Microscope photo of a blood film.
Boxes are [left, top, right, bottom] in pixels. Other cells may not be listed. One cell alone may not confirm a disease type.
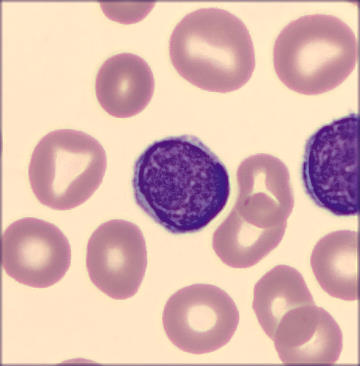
[131, 134, 231, 235]: chronic lymphocytic leukemia cell
[300, 110, 358, 217]: chronic lymphocytic leukemia cell